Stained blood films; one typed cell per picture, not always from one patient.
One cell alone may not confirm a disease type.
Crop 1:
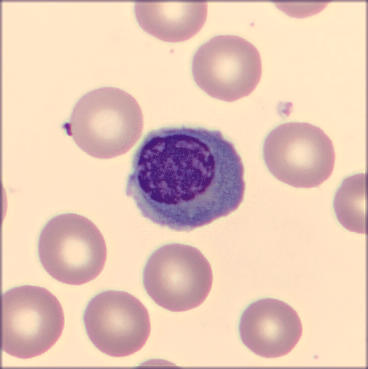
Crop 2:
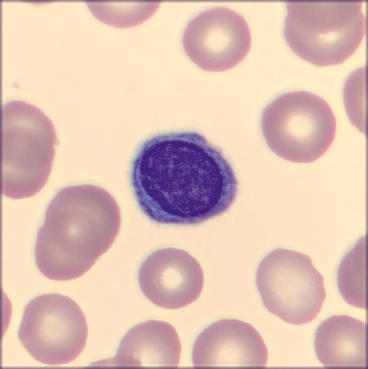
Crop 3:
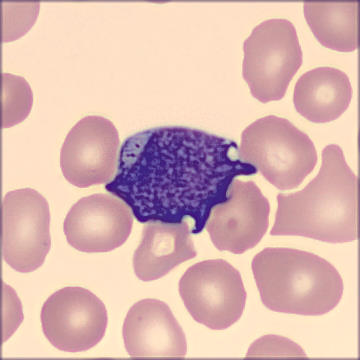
Crop 1: erythroblast
Crop 2: lymphocyte
Crop 3: lymphoblast